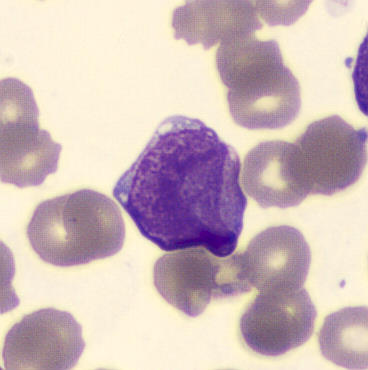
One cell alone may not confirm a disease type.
Peripheral blood smear.
This is an acute promyelocytic leukemia (AML-M3) cell.